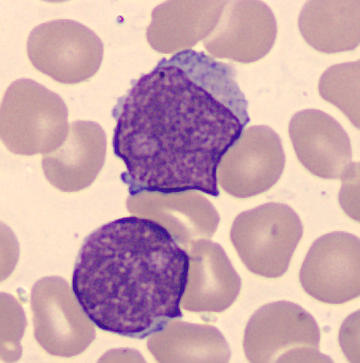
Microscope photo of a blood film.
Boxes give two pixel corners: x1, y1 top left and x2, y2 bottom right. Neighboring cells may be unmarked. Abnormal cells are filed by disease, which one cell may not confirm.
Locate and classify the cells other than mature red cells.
Mantle cell lymphoma cell: x1=70 y1=214 x2=189 y2=338
Mantle cell lymphoma cell: x1=110 y1=48 x2=249 y2=204